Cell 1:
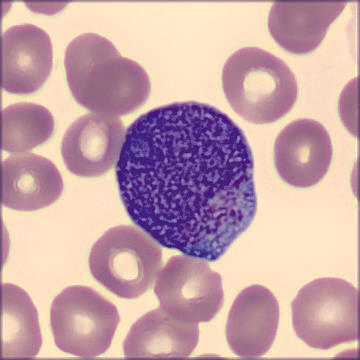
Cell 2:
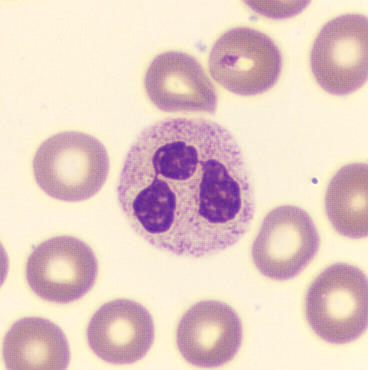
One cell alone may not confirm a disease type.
Stained blood films; one typed cell per picture, not always from one patient.
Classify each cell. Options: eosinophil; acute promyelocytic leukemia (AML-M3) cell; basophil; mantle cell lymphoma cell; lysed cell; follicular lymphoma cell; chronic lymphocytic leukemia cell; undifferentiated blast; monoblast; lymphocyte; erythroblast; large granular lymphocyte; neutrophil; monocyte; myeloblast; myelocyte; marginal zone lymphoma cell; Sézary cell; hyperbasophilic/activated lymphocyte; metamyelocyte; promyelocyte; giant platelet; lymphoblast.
Cell 1: acute promyelocytic leukemia (AML-M3) cell
Cell 2: neutrophil